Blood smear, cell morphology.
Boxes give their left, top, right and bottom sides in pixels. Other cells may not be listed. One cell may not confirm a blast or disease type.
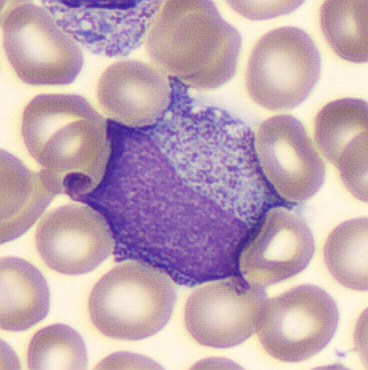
left=73, top=77, right=276, bottom=285: promyelocyte